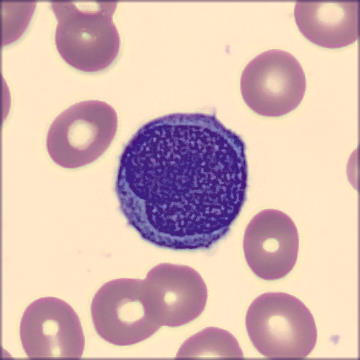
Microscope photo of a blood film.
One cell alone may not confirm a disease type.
Cell type: acute promyelocytic leukemia (AML-M3) cell.